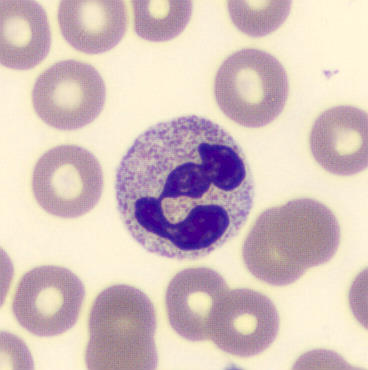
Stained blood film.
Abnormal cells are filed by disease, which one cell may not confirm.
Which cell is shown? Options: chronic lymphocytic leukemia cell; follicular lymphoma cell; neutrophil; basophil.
The cell is a neutrophil.